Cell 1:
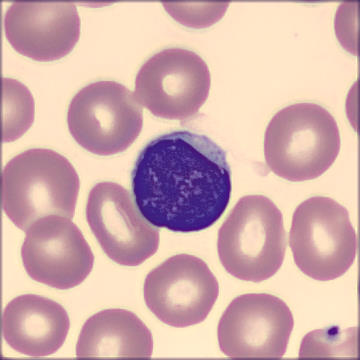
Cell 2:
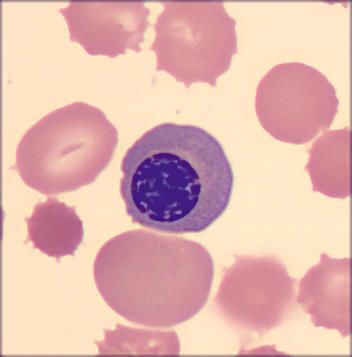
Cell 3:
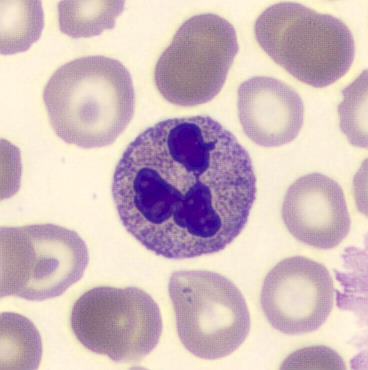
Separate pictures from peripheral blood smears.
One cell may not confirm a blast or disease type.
Cell 1: chronic lymphocytic leukemia cell
Cell 2: erythroblast
Cell 3: neutrophil